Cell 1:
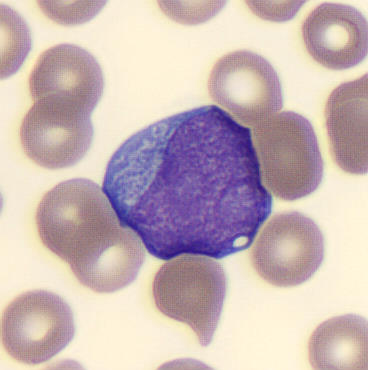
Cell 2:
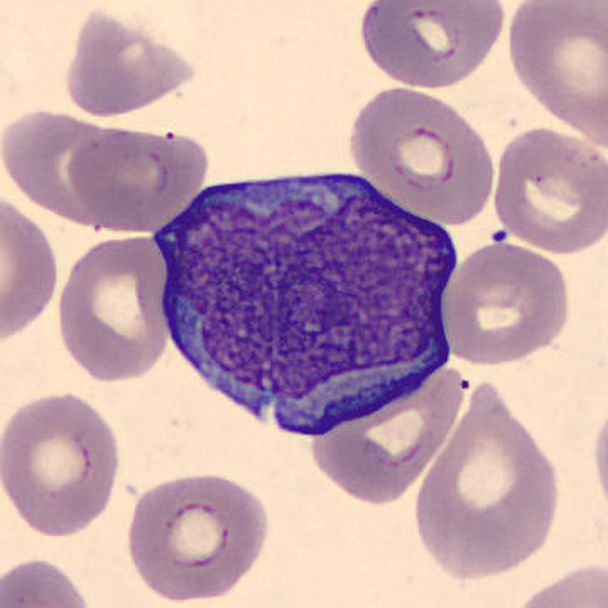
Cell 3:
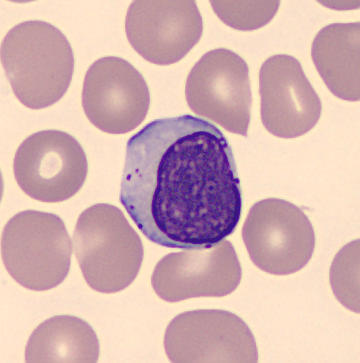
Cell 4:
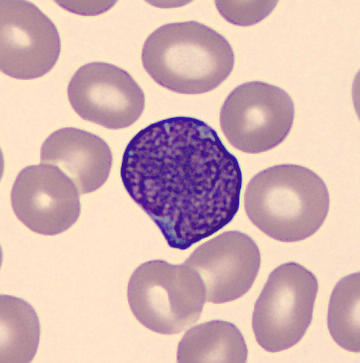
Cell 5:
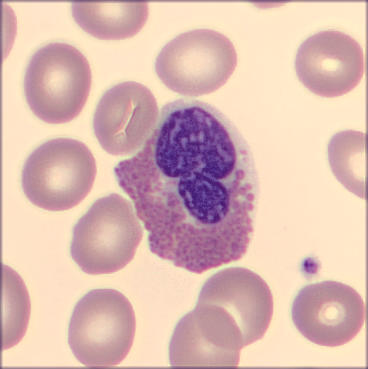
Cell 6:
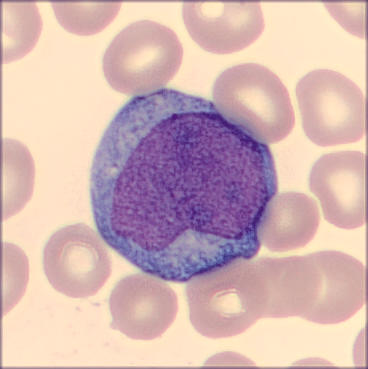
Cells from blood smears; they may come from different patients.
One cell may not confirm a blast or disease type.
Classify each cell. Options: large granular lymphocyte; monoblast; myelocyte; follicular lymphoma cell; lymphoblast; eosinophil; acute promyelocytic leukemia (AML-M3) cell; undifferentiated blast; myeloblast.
Cell 1: undifferentiated blast
Cell 2: myeloblast
Cell 3: large granular lymphocyte
Cell 4: lymphoblast
Cell 5: eosinophil
Cell 6: monoblast